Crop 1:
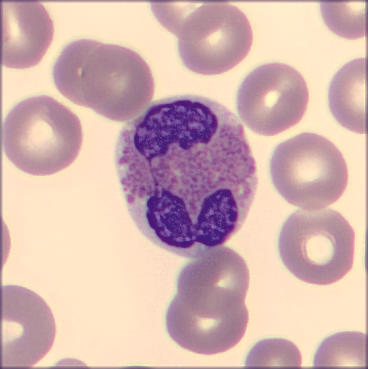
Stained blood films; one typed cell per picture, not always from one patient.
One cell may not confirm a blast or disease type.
Eosinophil.
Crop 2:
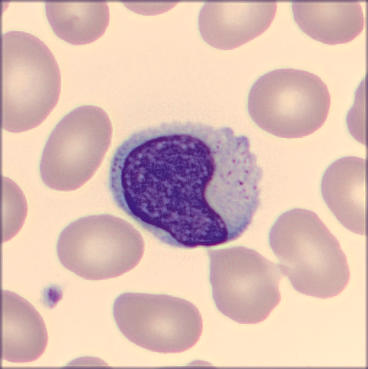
Large granular lymphocyte.